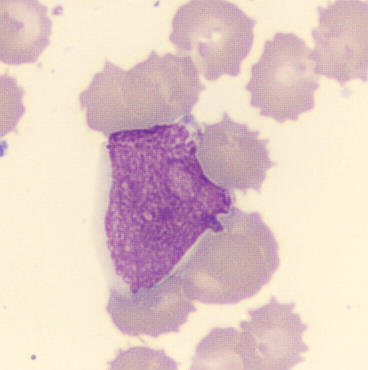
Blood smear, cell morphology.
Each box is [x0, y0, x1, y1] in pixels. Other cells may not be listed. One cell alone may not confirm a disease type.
[93, 119, 233, 300]: undifferentiated blast